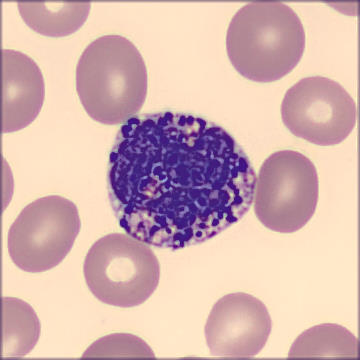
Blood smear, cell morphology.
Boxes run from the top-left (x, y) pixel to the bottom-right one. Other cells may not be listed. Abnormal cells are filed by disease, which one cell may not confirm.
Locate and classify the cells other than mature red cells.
Basophil: (106, 105) to (256, 250)